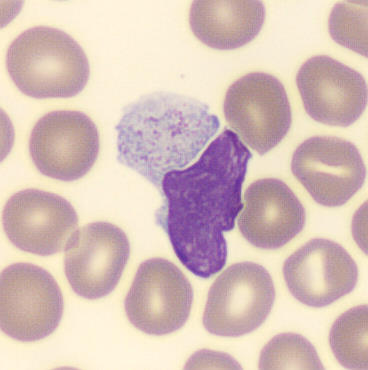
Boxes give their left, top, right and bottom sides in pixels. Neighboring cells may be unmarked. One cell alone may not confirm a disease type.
Microscope photo of a blood film.
Large granular lymphocyte: left=111, top=88, right=252, bottom=285